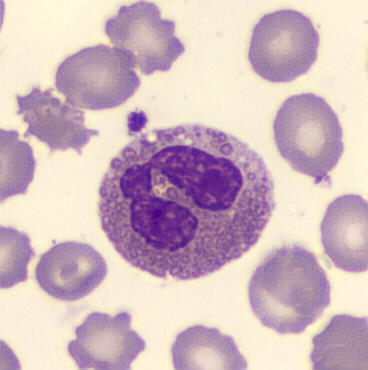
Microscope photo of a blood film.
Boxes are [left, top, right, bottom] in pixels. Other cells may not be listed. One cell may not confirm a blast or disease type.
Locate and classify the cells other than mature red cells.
Eosinophil: [96, 119, 274, 285]